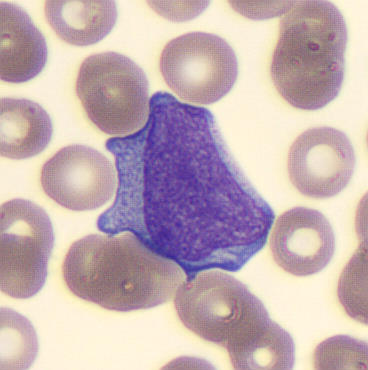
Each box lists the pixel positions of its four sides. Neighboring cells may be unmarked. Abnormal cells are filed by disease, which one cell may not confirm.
Blood smear, cell morphology.
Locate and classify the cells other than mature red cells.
Myeloblast: left=94, top=86, right=278, bottom=280